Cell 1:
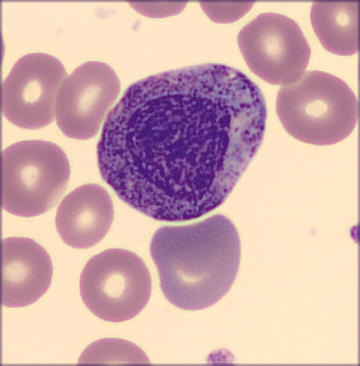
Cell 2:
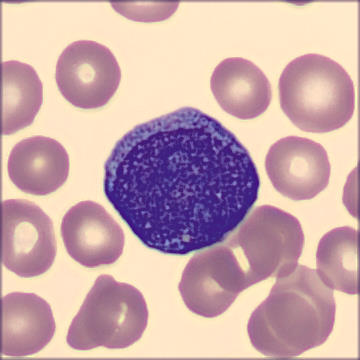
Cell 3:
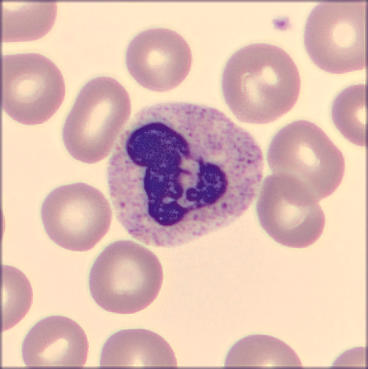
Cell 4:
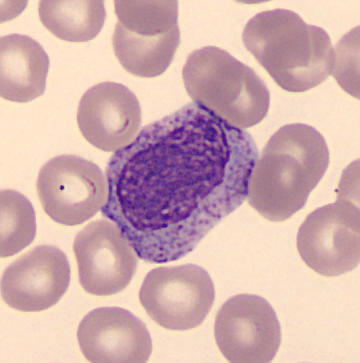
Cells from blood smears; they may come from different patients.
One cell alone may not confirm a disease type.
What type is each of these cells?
Cell 1: myelocyte
Cell 2: acute promyelocytic leukemia (AML-M3) cell
Cell 3: neutrophil
Cell 4: myelocyte